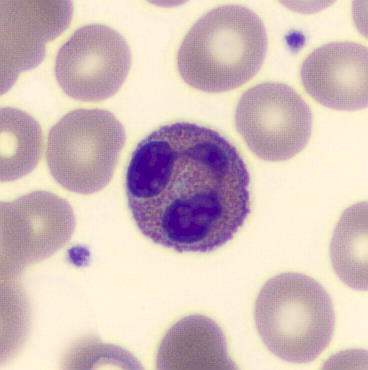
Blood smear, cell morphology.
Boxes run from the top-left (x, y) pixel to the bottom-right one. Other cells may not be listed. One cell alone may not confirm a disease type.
(123, 117) to (255, 257): eosinophil